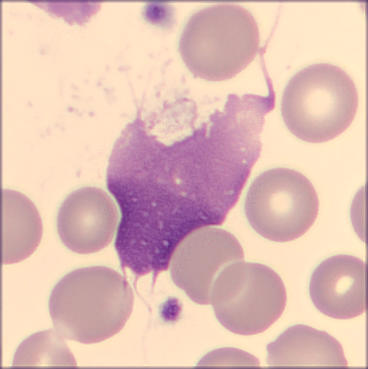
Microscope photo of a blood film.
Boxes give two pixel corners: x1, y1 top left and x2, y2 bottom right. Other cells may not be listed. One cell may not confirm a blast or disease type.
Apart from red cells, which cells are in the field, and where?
Lysed cell: x1=108 y1=107 x2=260 y2=273